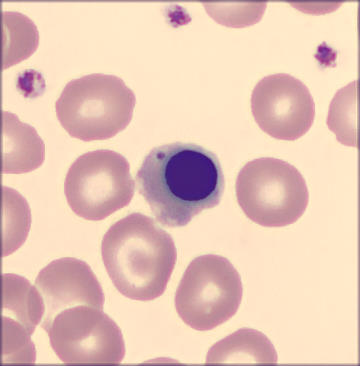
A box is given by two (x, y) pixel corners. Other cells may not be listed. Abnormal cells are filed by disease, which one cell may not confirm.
Peripheral blood smear.
(137, 141)-(225, 225): erythroblast